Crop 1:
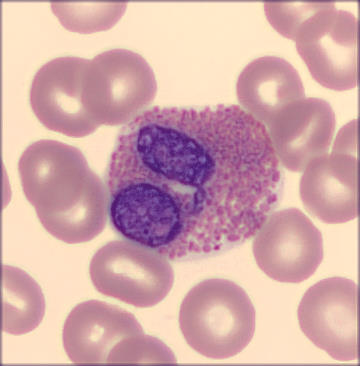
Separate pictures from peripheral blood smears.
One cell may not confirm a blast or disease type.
Eosinophil.
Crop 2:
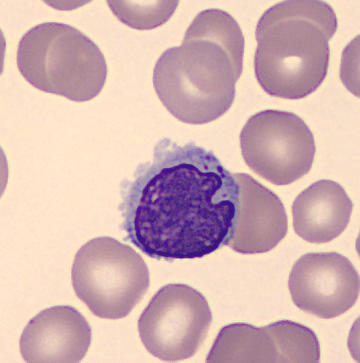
Large granular lymphocyte.
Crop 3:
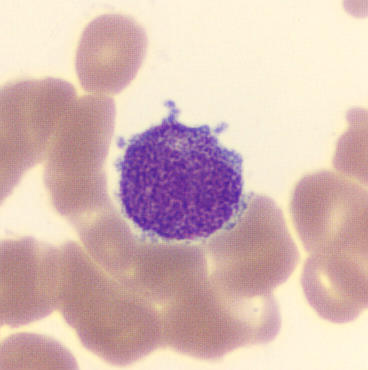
Acute promyelocytic leukemia (AML-M3) cell.
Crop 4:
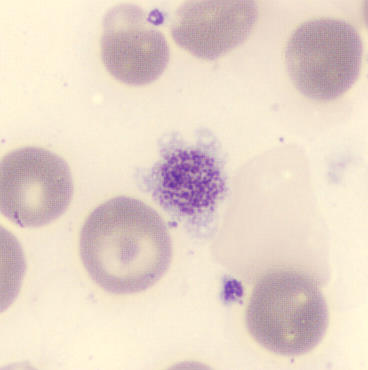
Giant platelet.